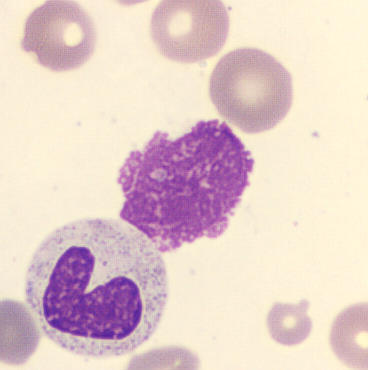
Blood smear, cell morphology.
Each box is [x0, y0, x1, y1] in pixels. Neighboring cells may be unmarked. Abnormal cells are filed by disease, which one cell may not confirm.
Lysed cell: [116, 117, 257, 252]